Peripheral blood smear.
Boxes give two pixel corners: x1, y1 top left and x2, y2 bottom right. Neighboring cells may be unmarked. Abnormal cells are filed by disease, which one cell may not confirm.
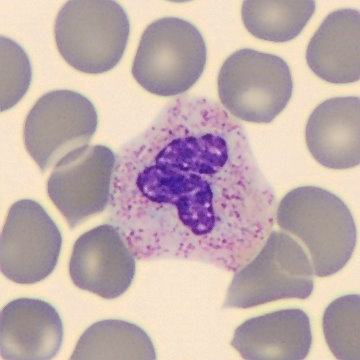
Neutrophil: x1=109 y1=95 x2=278 y2=273